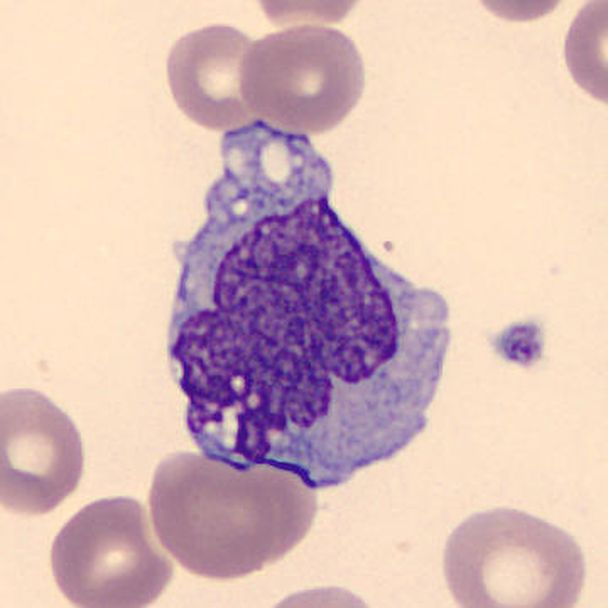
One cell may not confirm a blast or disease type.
Stained blood film.
This is a monocyte.